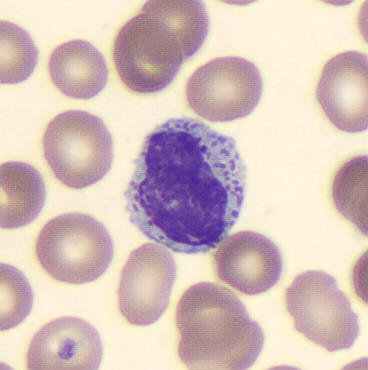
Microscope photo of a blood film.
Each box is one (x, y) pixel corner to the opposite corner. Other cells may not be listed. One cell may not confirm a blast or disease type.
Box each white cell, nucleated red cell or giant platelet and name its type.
Large granular lymphocyte: (122, 114) to (250, 257)